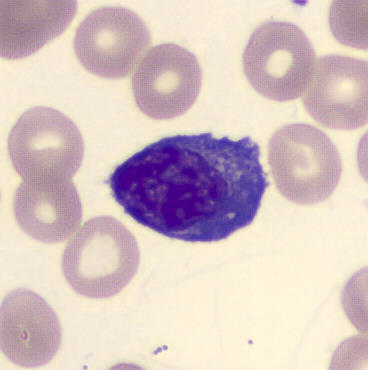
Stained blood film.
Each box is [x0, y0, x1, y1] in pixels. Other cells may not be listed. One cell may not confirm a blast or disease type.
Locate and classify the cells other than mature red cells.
Hyperbasophilic/activated lymphocyte: [106, 126, 270, 245]